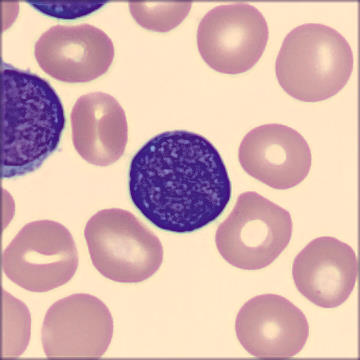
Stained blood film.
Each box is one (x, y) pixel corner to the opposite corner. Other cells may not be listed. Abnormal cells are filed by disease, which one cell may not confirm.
Undifferentiated blast: (127, 128) to (232, 234)